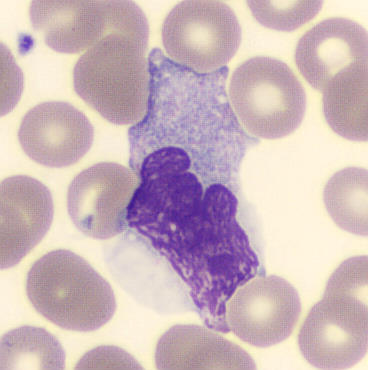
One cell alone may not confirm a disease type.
Blood smear, cell morphology.
Monocyte.